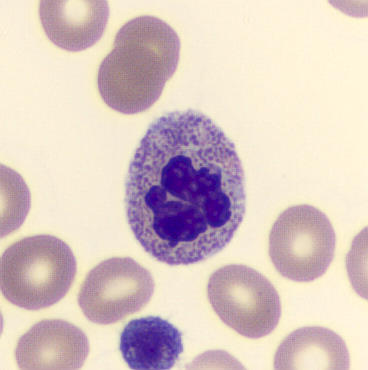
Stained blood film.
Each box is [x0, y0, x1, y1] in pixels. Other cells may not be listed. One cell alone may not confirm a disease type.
Neutrophil: [122, 108, 252, 268]